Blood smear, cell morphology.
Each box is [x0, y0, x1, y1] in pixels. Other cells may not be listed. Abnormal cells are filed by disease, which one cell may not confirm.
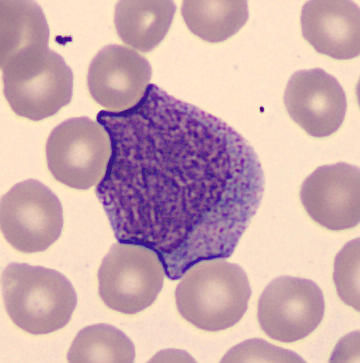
Promyelocyte: [92, 83, 261, 284]